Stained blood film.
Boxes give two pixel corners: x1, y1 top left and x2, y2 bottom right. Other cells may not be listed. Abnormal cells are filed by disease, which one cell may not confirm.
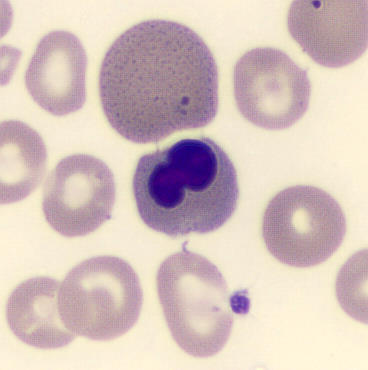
Erythroblast: x1=131 y1=133 x2=241 y2=238